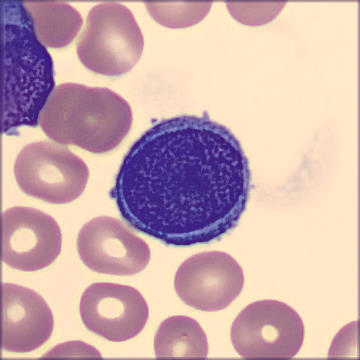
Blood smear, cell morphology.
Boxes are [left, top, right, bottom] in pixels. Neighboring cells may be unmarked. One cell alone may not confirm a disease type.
Acute promyelocytic leukemia (AML-M3) cell: [111, 112, 254, 249]